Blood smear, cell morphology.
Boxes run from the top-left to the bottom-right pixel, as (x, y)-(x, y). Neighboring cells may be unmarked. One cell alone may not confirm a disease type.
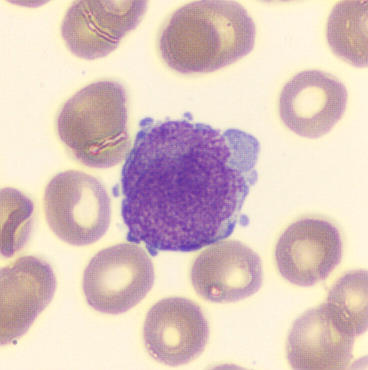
Acute promyelocytic leukemia (AML-M3) cell: (114, 110)-(262, 257)